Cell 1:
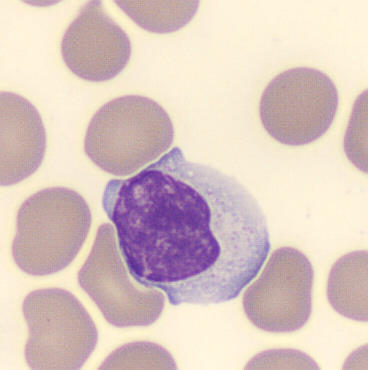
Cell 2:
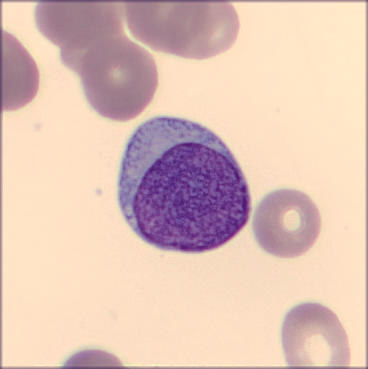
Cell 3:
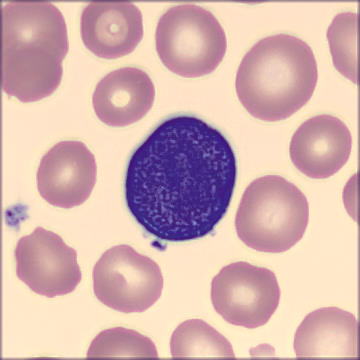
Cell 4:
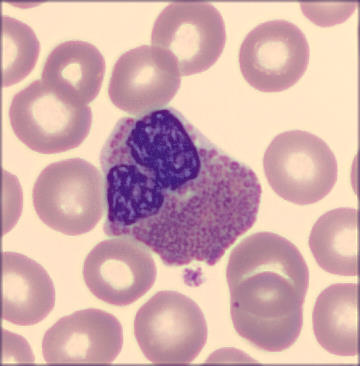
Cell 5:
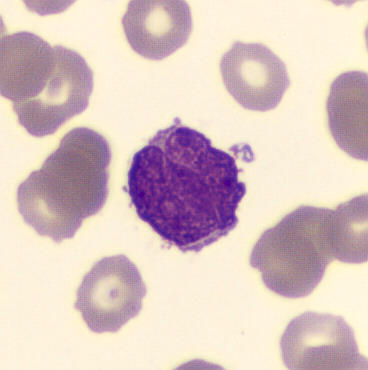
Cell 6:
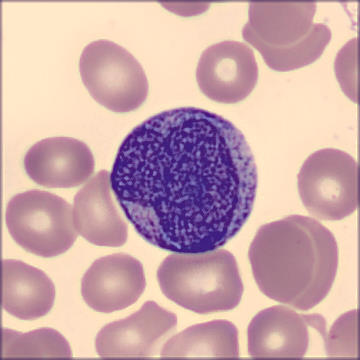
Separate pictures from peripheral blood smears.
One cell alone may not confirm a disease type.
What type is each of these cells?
Cell 1: large granular lymphocyte
Cell 2: myeloblast
Cell 3: lymphoblast
Cell 4: eosinophil
Cell 5: acute promyelocytic leukemia (AML-M3) cell
Cell 6: acute promyelocytic leukemia (AML-M3) cell